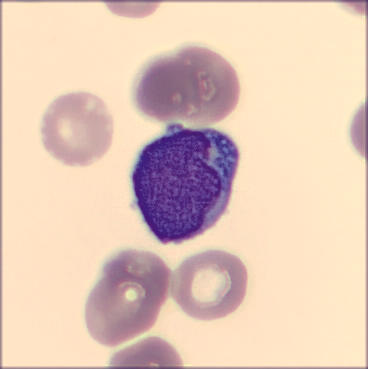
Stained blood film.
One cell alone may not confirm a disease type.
Lymphocyte.